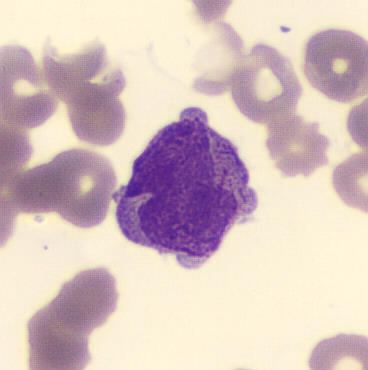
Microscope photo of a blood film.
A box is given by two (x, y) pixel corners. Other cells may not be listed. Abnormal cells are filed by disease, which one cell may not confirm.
(115, 107)-(258, 269): acute promyelocytic leukemia (AML-M3) cell